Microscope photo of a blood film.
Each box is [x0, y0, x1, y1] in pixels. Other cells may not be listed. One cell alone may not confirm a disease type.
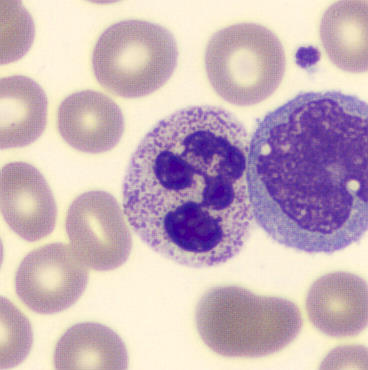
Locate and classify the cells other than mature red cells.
Neutrophil: [120, 103, 260, 270]
Monocyte: [244, 87, 368, 260]